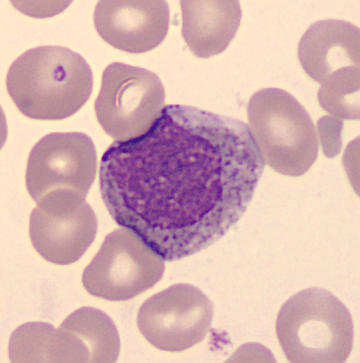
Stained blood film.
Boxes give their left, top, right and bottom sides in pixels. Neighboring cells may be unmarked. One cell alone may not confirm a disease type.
left=98, top=103, right=264, bottom=261: myelocyte